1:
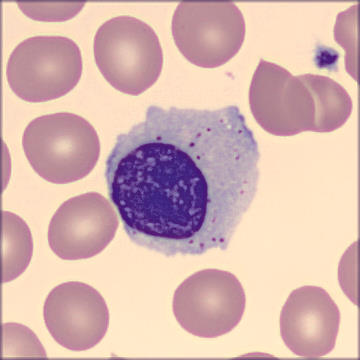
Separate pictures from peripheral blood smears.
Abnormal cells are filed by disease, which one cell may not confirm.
Large granular lymphocyte.
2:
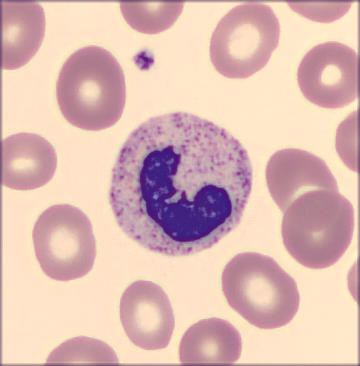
Neutrophil.
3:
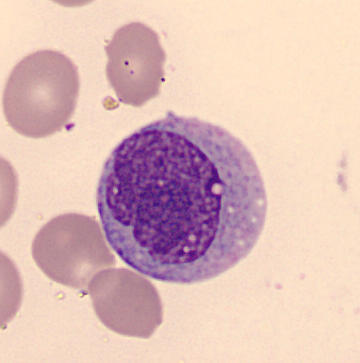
Monoblast.